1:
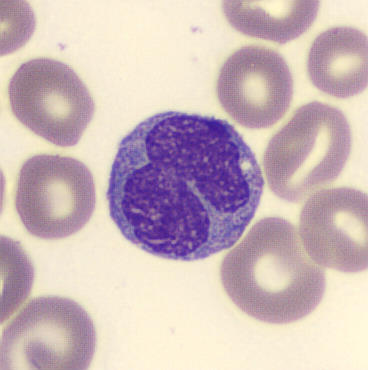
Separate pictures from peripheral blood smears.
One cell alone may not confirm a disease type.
Monocyte.
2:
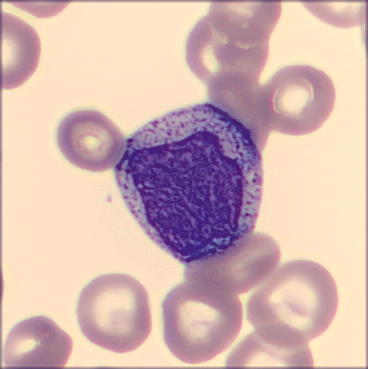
Myelocyte.
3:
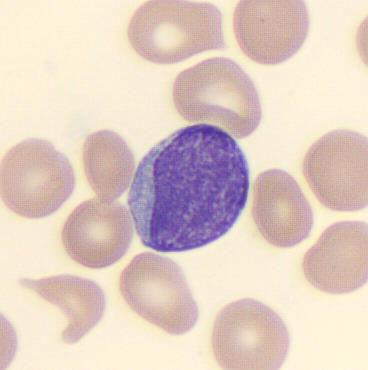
Myeloblast.